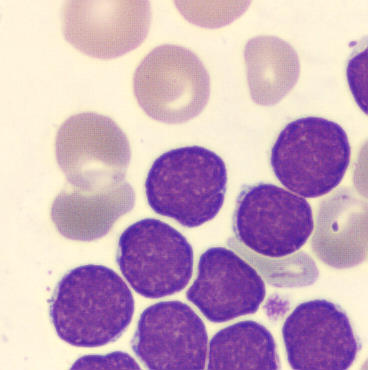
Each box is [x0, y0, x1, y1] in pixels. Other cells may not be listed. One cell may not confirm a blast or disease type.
Peripheral blood smear.
8 cells are marked: follicular lymphoma cell (8).
[47, 262, 134, 348]: follicular lymphoma cell
[115, 216, 193, 296]: follicular lymphoma cell
[137, 311, 202, 370]: follicular lymphoma cell
[144, 142, 229, 227]: follicular lymphoma cell
[192, 241, 269, 330]: follicular lymphoma cell
[231, 179, 312, 255]: follicular lymphoma cell
[282, 121, 350, 196]: follicular lymphoma cell
[284, 296, 342, 366]: follicular lymphoma cell